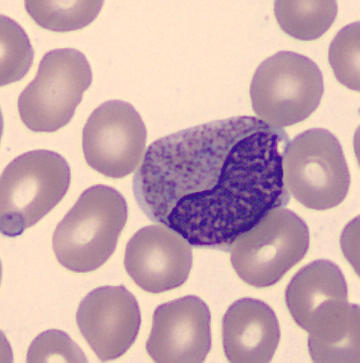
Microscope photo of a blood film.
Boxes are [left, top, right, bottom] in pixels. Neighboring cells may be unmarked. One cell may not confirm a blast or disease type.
Metamyelocyte: [131, 113, 291, 253]